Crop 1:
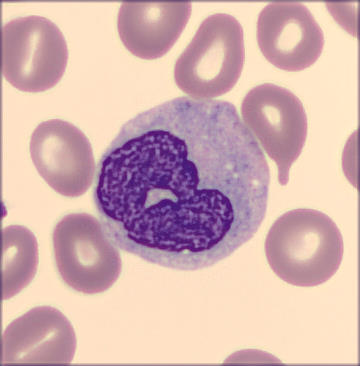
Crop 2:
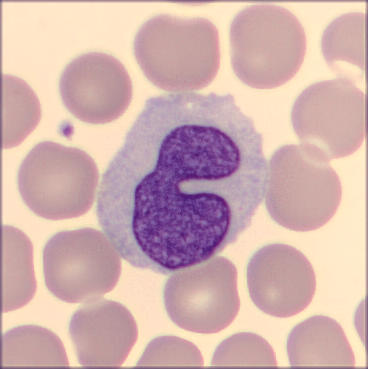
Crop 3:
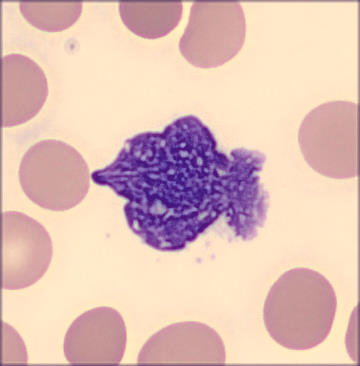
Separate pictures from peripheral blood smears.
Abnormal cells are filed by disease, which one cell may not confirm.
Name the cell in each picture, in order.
Crop 1: monocyte
Crop 2: monocyte
Crop 3: lysed cell